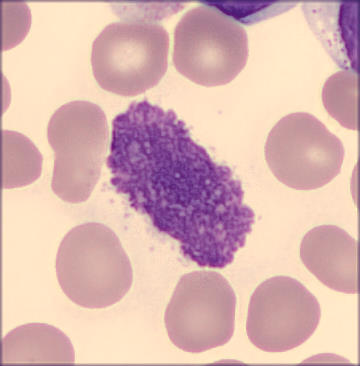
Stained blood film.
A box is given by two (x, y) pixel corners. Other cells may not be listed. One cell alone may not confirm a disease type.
Lysed cell: (103, 100)-(252, 269)